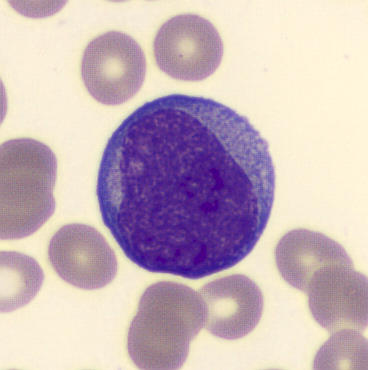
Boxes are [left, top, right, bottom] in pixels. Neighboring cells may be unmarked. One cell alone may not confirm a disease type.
Microscope photo of a blood film.
[92, 89, 279, 281]: undifferentiated blast